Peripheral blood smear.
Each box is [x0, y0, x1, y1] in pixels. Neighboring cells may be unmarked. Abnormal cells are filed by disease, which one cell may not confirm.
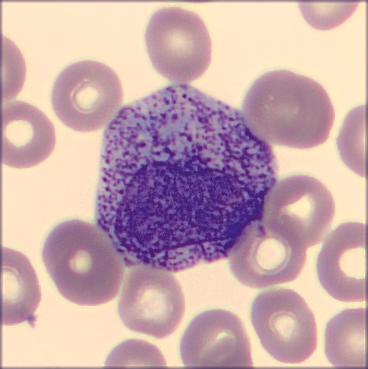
[90, 81, 278, 274]: myelocyte